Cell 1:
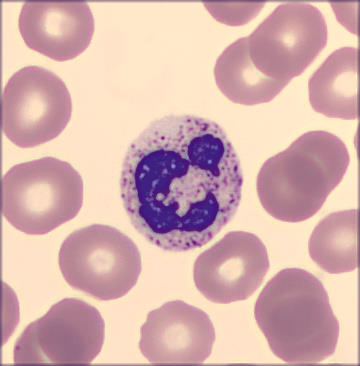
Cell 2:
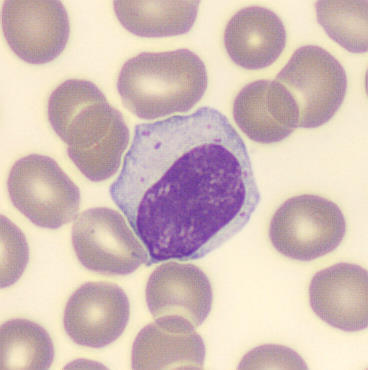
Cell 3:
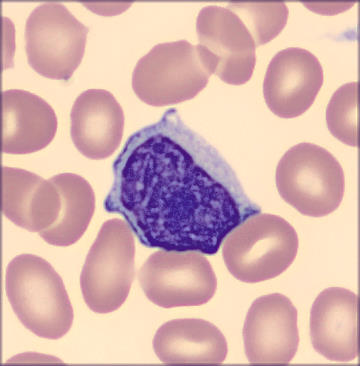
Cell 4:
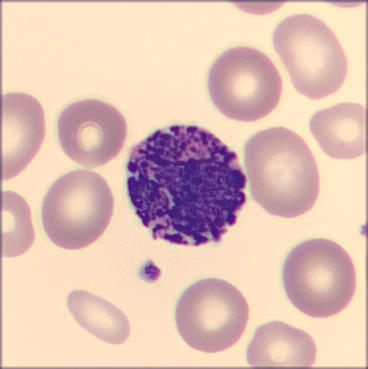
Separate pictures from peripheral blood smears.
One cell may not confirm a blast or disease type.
Cell 1: neutrophil
Cell 2: large granular lymphocyte
Cell 3: chronic lymphocytic leukemia cell
Cell 4: basophil